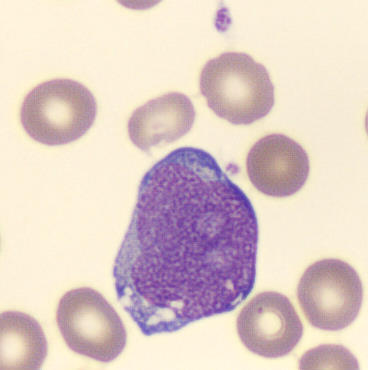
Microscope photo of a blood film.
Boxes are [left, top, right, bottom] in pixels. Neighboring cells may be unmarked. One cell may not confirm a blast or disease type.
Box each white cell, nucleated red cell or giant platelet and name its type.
Undifferentiated blast: [109, 143, 262, 336]